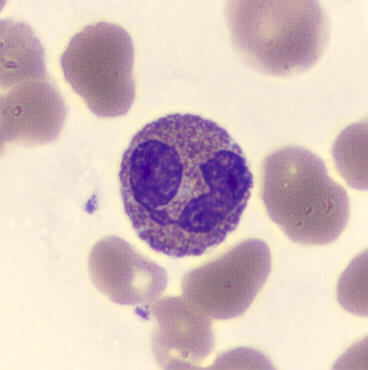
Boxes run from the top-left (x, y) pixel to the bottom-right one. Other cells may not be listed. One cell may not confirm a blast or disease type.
Blood smear, cell morphology.
Eosinophil: (116, 108) to (256, 259)